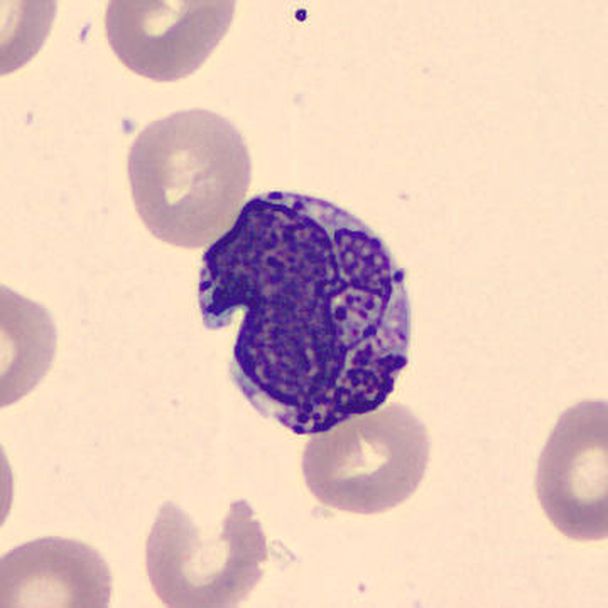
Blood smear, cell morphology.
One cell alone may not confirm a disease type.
This is a basophil.